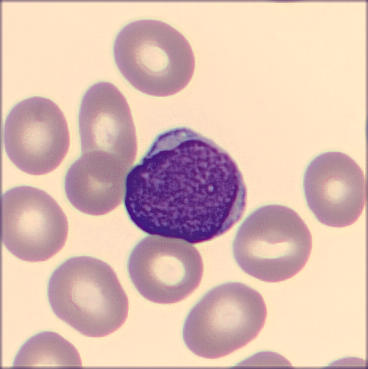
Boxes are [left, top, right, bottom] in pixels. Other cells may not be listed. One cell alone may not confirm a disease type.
Blood smear, cell morphology.
[122, 125, 247, 245]: lymphoblast